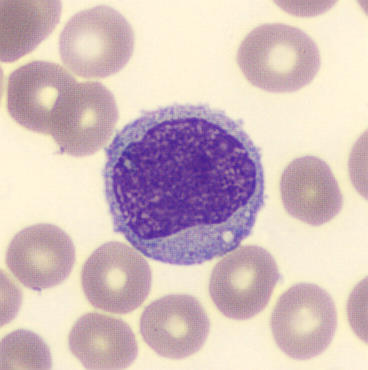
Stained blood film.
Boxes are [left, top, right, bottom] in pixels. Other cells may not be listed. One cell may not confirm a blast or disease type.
Monocyte: [102, 99, 269, 268]